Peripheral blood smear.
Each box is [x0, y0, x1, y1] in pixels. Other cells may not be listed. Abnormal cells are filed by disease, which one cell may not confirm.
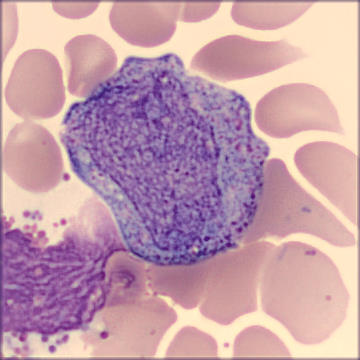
Promyelocyte: [59, 49, 270, 266]